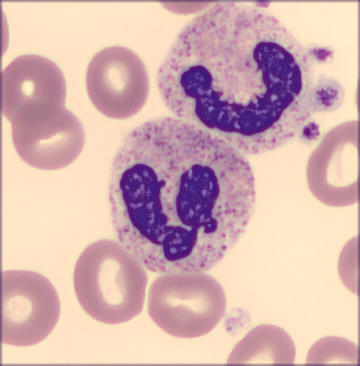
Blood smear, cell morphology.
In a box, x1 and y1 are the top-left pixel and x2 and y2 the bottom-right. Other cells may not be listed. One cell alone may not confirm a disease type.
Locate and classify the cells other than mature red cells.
Neutrophil: x1=106 y1=116 x2=255 y2=276
Neutrophil: x1=156 y1=2 x2=308 y2=157